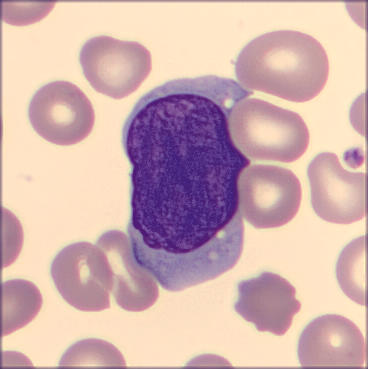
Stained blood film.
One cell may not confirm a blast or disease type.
Sézary cell.